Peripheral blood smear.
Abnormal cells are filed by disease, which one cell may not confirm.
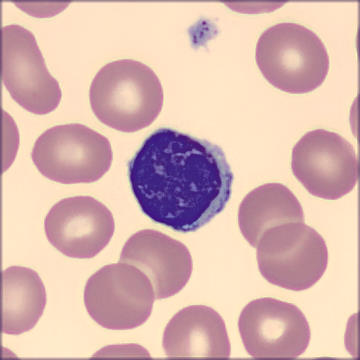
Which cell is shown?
This is a chronic lymphocytic leukemia cell.